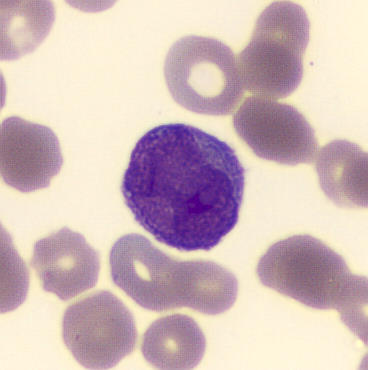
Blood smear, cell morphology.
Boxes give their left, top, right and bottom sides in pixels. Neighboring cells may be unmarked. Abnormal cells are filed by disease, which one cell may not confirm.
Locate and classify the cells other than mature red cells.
Acute promyelocytic leukemia (AML-M3) cell: left=118, top=121, right=248, bottom=252